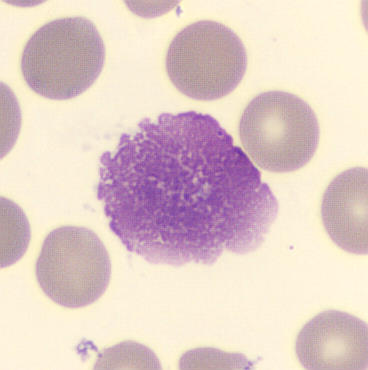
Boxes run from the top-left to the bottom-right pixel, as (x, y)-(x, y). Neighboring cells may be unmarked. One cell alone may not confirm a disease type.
Stained blood film.
Lysed cell: (95, 107)-(278, 268)